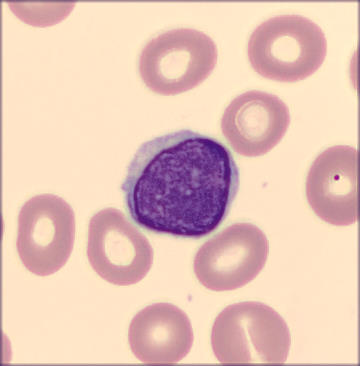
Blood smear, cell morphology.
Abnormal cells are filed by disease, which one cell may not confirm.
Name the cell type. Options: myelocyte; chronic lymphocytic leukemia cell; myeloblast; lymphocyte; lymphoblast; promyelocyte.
The cell is a chronic lymphocytic leukemia cell.